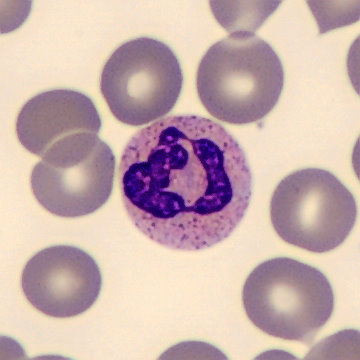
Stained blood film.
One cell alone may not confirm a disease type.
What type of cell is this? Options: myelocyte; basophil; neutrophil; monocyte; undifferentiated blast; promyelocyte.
Neutrophil.